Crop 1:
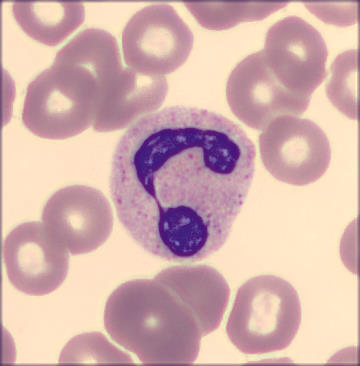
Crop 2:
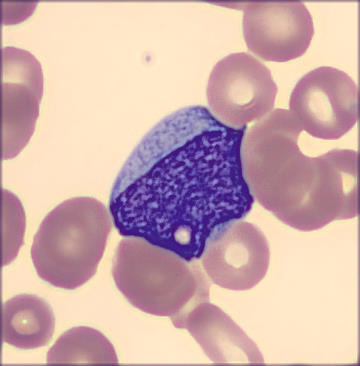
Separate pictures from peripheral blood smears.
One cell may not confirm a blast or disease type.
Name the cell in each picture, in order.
Crop 1: neutrophil
Crop 2: myeloblast